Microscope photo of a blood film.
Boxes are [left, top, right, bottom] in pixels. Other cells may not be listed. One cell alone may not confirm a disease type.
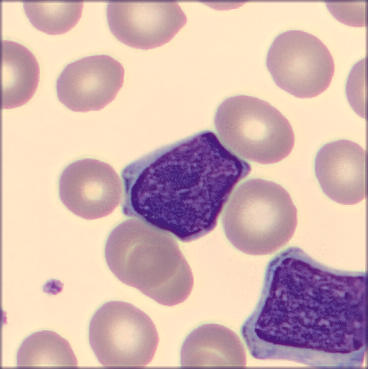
[121, 129, 247, 241]: chronic lymphocytic leukemia cell
[260, 217, 368, 367]: chronic lymphocytic leukemia cell